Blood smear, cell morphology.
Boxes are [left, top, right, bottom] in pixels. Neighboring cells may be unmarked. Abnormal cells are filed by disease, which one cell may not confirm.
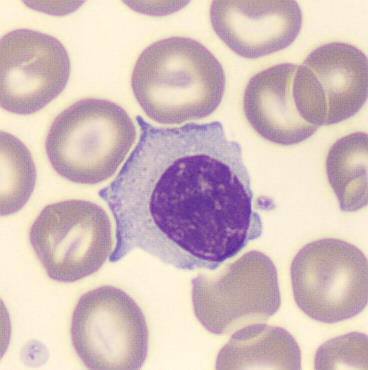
Large granular lymphocyte: [102, 116, 259, 273]